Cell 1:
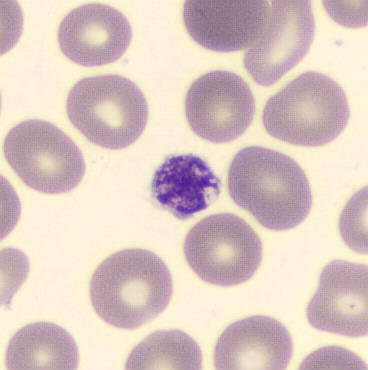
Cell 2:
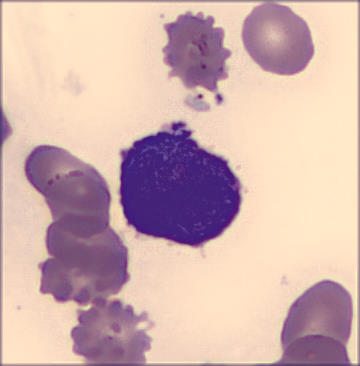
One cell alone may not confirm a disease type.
Stained blood films; one typed cell per picture, not always from one patient.
Cell 1: giant platelet
Cell 2: acute promyelocytic leukemia (AML-M3) cell